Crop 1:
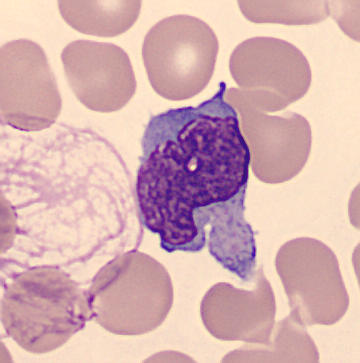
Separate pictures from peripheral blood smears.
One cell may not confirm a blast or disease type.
Hyperbasophilic/activated lymphocyte.
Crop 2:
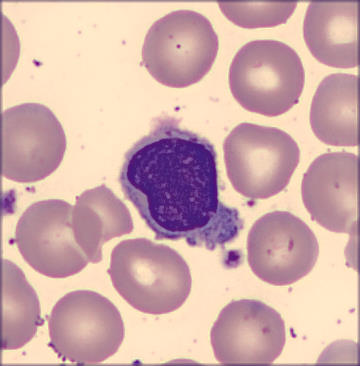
Large granular lymphocyte.
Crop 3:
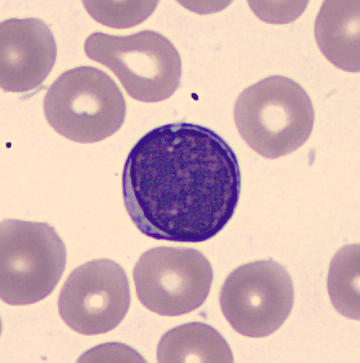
Chronic lymphocytic leukemia cell.
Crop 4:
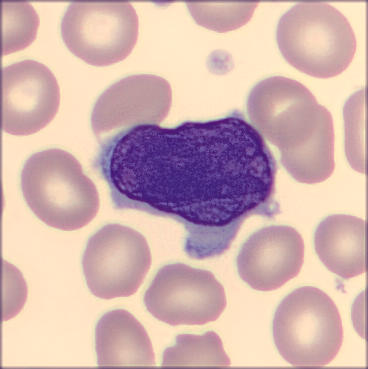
Sézary cell.
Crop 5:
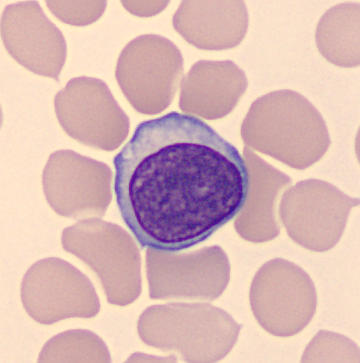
Hyperbasophilic/activated lymphocyte.
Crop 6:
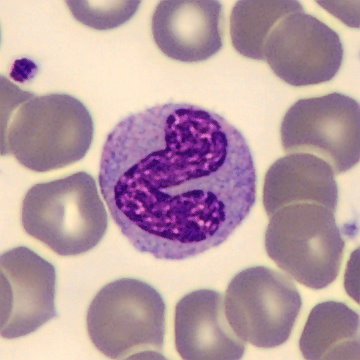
Monocyte.